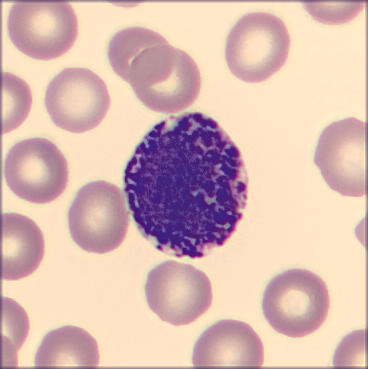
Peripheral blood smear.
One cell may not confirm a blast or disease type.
The cell is a basophil.